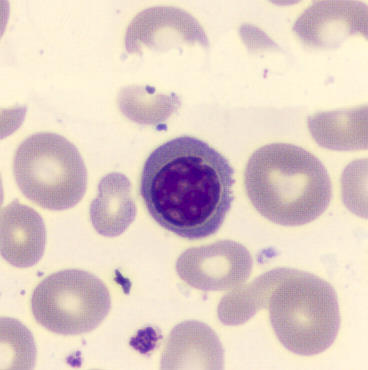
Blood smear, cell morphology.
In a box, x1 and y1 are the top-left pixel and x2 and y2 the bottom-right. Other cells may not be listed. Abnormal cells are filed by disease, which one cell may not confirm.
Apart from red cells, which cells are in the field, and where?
Erythroblast: x1=140 y1=135 x2=236 y2=241